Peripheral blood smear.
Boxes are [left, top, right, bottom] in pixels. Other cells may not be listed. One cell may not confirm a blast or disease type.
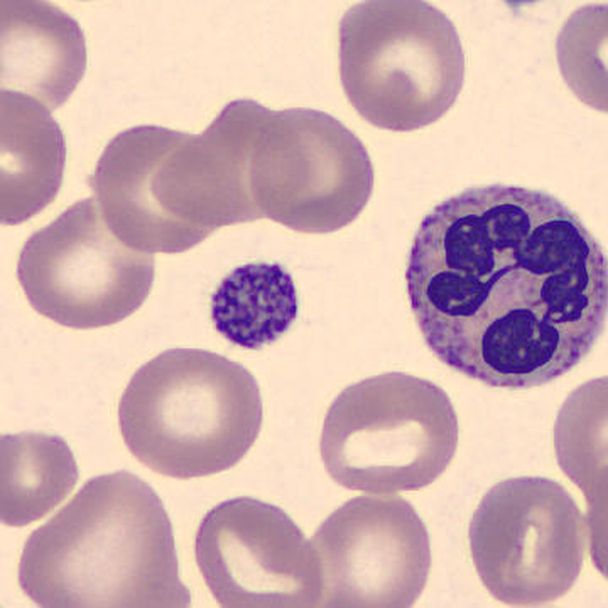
[403, 178, 608, 392]: neutrophil